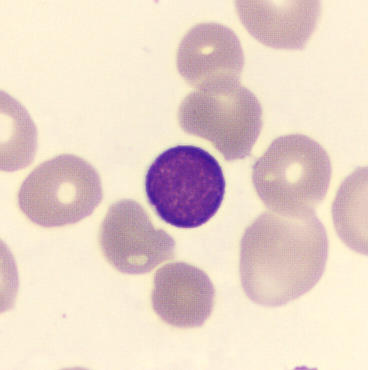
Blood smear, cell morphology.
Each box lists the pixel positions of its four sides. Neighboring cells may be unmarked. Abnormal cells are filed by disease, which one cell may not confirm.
Follicular lymphoma cell: left=144, top=143, right=226, bottom=228